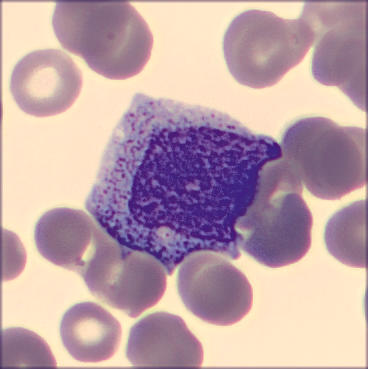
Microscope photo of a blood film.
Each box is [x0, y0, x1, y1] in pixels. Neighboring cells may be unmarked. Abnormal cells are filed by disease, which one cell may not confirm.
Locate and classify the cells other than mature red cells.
Myelocyte: [84, 93, 274, 274]